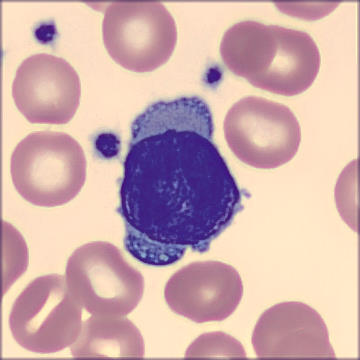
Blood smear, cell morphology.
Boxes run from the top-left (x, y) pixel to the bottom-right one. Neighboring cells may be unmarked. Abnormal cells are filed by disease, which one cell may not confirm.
(115, 95) to (242, 266): Sézary cell